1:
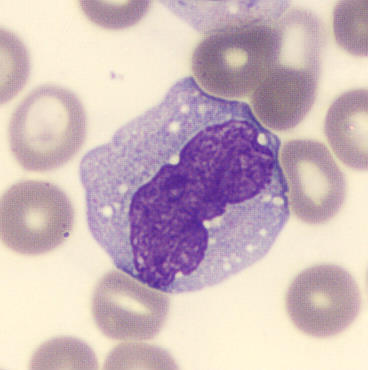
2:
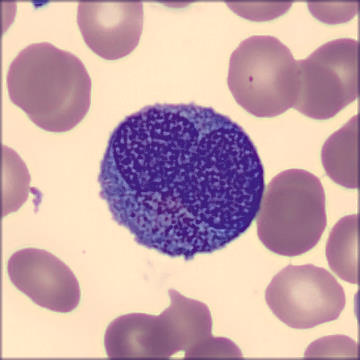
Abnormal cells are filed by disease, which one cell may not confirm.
Stained blood films; one typed cell per picture, not always from one patient.
1: monocyte
2: acute promyelocytic leukemia (AML-M3) cell